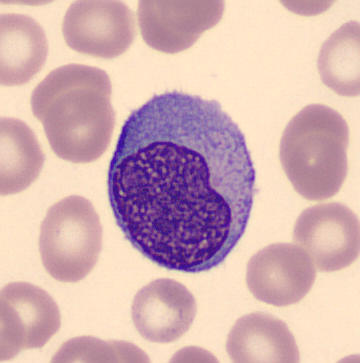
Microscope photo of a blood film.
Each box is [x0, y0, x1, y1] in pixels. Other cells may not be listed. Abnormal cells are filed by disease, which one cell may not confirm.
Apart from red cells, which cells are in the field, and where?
Hyperbasophilic/activated lymphocyte: [103, 89, 259, 274]